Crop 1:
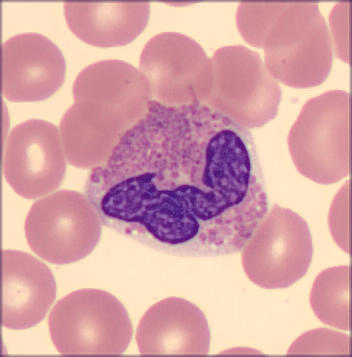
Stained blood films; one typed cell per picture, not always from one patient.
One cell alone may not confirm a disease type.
Eosinophil.
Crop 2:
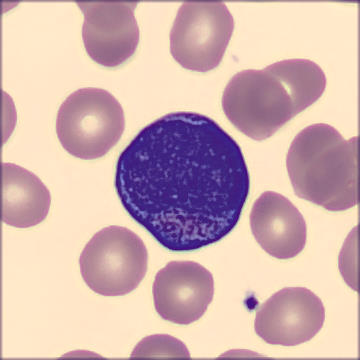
Acute promyelocytic leukemia (AML-M3) cell.
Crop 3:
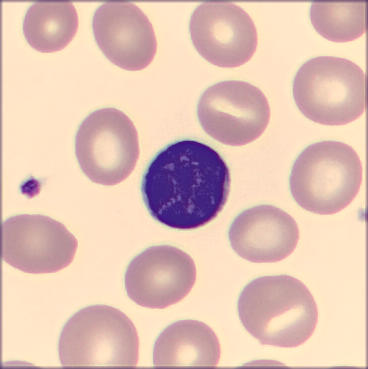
Chronic lymphocytic leukemia cell.
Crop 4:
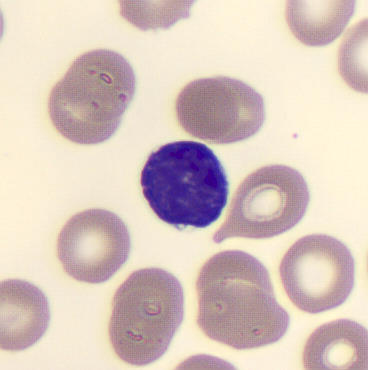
Lymphoblast.